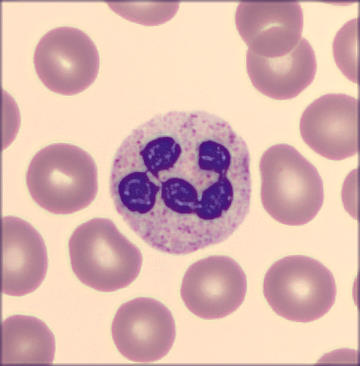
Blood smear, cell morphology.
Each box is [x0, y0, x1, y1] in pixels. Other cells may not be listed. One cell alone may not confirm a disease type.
[109, 106, 253, 255]: neutrophil